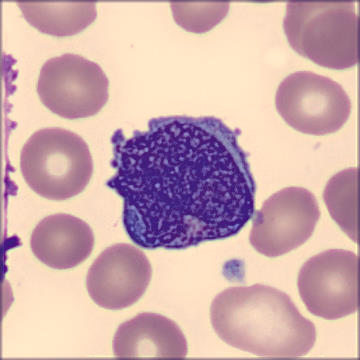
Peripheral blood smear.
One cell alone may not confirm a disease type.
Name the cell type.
Acute promyelocytic leukemia (AML-M3) cell.